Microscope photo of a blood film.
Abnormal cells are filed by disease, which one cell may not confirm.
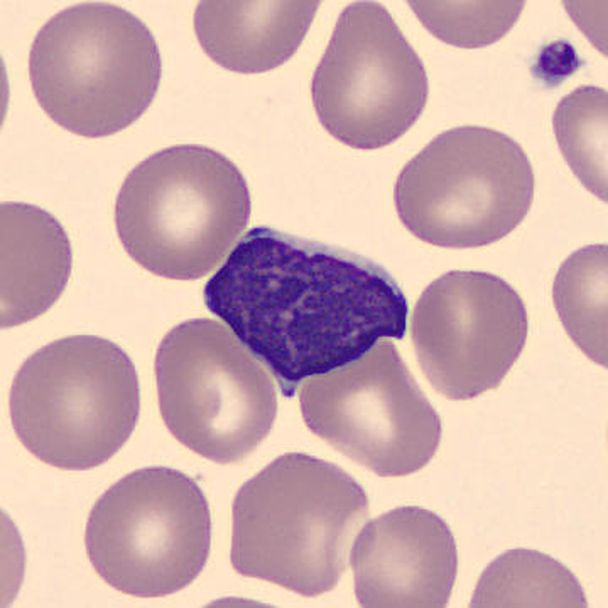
Chronic lymphocytic leukemia cell.